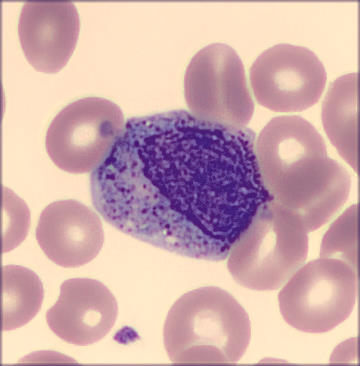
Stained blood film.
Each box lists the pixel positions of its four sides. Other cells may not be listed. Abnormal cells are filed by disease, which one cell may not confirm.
Myelocyte: left=88, top=106, right=266, bottom=262